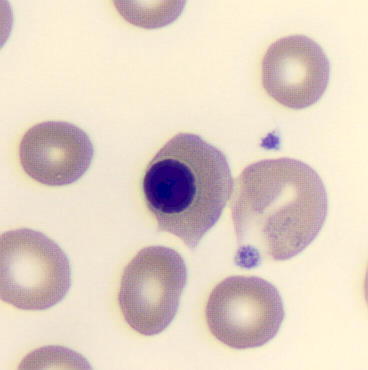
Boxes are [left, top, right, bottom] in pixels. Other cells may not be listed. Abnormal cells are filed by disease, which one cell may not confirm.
Peripheral blood smear.
[141, 131, 233, 248]: erythroblast